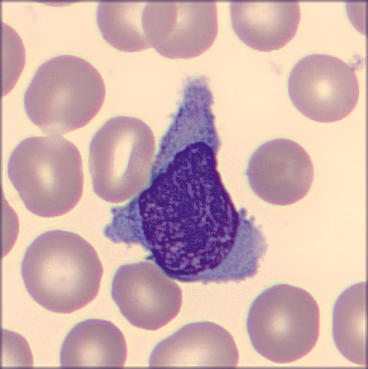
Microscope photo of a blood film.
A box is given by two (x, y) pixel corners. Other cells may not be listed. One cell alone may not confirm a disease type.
Hyperbasophilic/activated lymphocyte: (105, 78)-(262, 287)